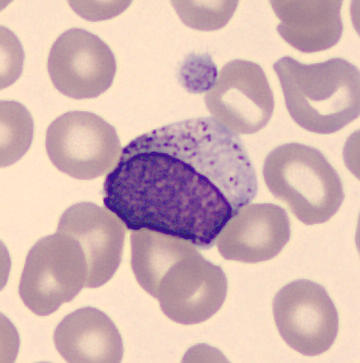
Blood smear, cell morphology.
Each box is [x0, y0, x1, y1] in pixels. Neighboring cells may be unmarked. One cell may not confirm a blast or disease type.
[100, 115, 255, 250]: myelocyte